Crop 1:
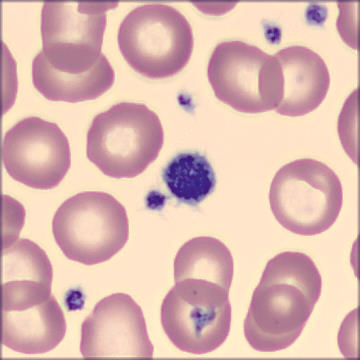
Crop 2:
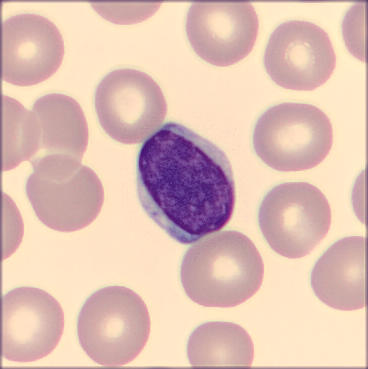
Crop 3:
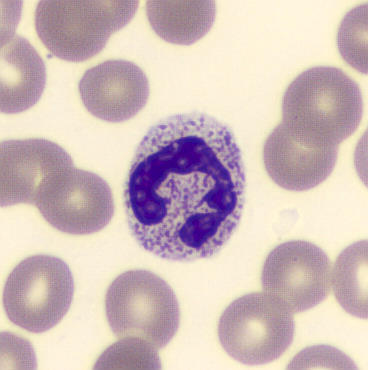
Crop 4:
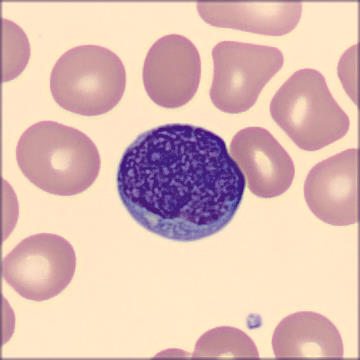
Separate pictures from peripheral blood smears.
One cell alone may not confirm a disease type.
Crop 1: giant platelet
Crop 2: chronic lymphocytic leukemia cell
Crop 3: neutrophil
Crop 4: undifferentiated blast